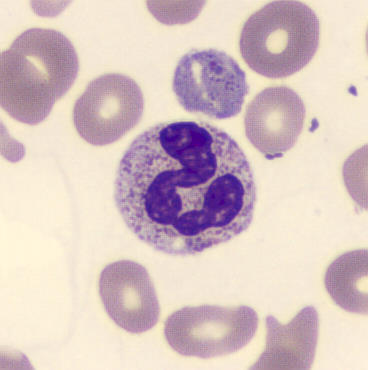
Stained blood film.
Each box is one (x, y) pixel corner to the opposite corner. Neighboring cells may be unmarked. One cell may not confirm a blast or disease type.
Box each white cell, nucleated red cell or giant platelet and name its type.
Neutrophil: (112, 118) to (260, 260)